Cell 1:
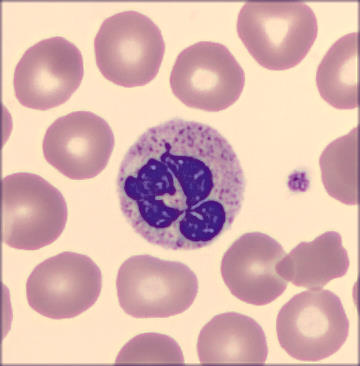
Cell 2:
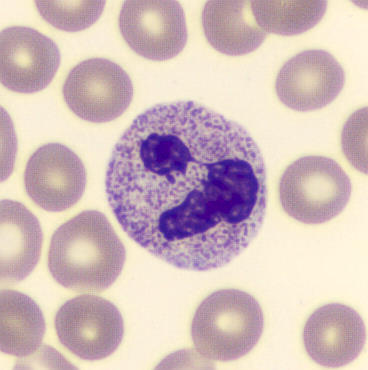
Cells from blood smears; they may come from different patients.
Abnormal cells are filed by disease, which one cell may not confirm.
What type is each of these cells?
Cell 1: neutrophil
Cell 2: neutrophil